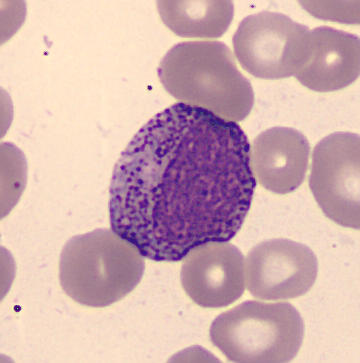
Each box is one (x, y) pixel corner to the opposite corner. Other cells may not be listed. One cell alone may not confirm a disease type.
Microscope photo of a blood film.
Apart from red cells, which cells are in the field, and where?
Promyelocyte: (106, 102) to (257, 263)